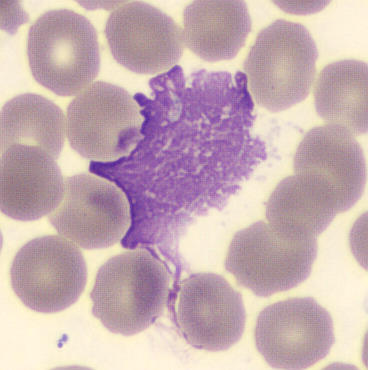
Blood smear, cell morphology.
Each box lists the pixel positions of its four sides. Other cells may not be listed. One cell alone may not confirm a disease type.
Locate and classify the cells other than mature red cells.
Lysed cell: left=92, top=62, right=265, bottom=251